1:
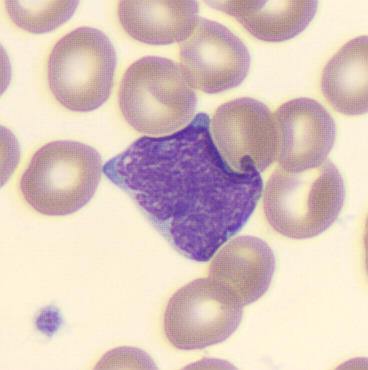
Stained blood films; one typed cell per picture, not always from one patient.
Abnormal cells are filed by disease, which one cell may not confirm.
Lymphoblast.
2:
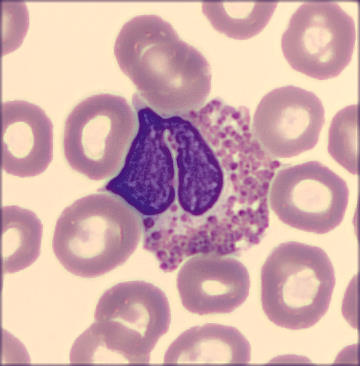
Eosinophil.
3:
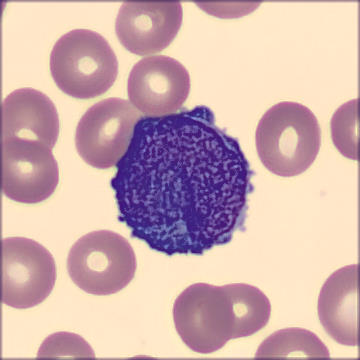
Acute promyelocytic leukemia (AML-M3) cell.
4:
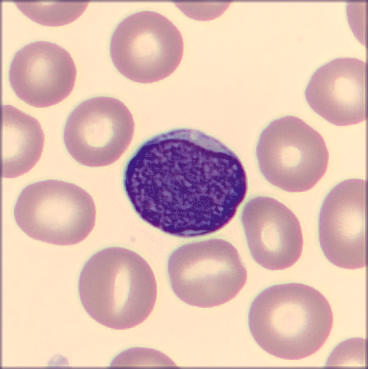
Lymphocyte.
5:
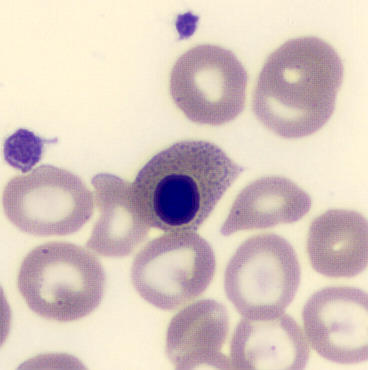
Erythroblast.
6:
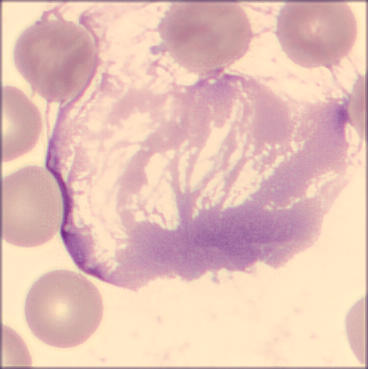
Lysed cell.